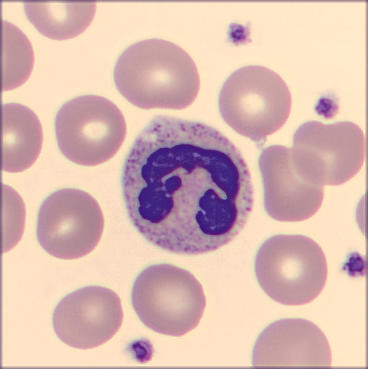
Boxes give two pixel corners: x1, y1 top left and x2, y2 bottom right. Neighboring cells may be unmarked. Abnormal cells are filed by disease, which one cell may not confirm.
Blood smear, cell morphology.
Neutrophil: x1=119 y1=114 x2=256 y2=259